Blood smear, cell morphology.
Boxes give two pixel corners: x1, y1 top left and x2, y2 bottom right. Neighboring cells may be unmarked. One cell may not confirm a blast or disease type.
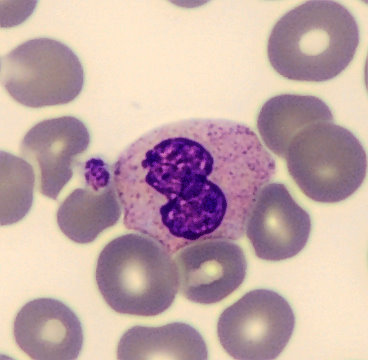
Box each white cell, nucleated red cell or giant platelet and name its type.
Neutrophil: x1=110 y1=115 x2=276 y2=257